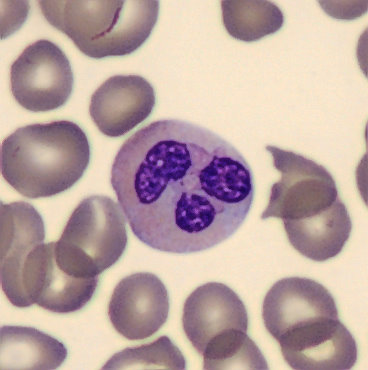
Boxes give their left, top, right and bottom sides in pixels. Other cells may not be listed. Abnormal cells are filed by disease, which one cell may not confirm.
Microscope photo of a blood film.
left=108, top=117, right=257, bottom=258: neutrophil